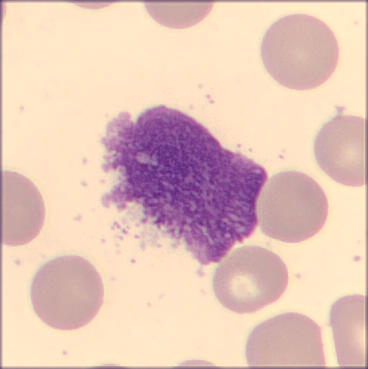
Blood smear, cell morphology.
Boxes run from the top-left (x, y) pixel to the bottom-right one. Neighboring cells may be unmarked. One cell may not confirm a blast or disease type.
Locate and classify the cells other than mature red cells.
Lysed cell: (98, 105) to (264, 267)